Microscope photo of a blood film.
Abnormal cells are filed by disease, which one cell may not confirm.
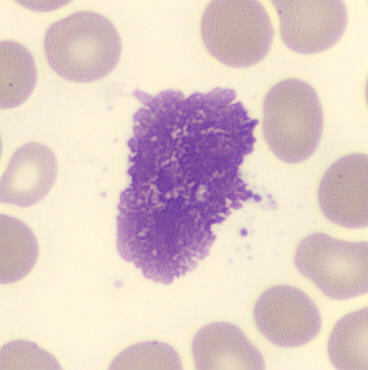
The cell is a lysed cell.